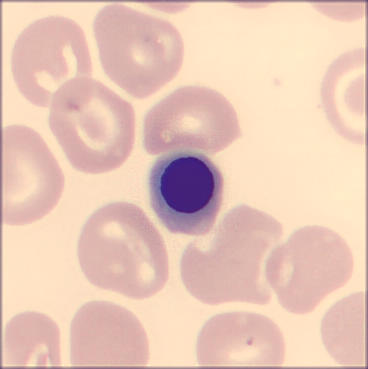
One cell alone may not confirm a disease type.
Peripheral blood smear.
Erythroblast.